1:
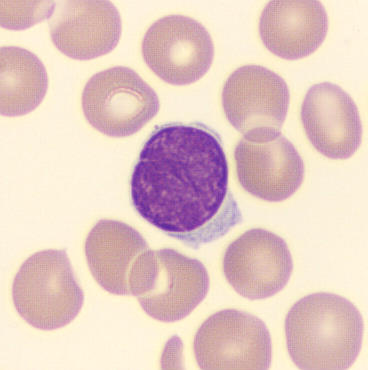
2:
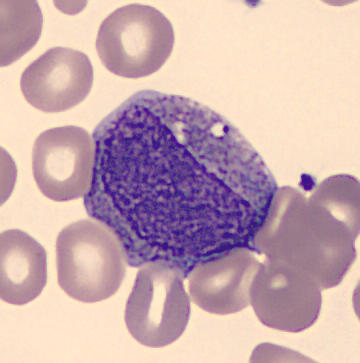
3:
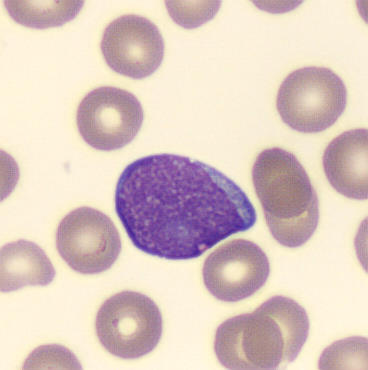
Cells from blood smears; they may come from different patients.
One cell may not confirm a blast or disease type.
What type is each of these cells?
1: Sézary cell
2: promyelocyte
3: undifferentiated blast